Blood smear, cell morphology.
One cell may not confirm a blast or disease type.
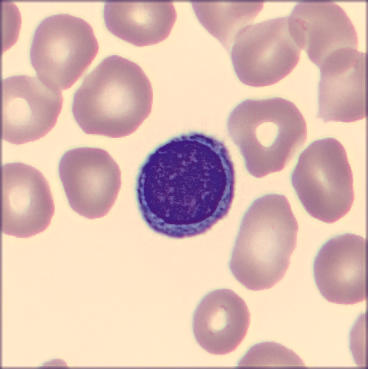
This is a lymphocyte.